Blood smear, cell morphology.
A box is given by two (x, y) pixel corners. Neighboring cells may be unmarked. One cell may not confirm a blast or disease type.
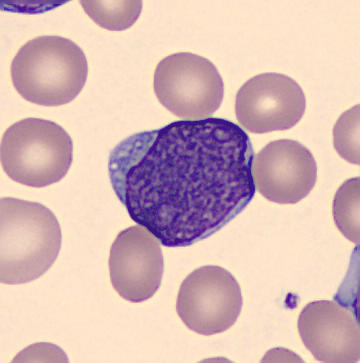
(106, 115)-(258, 248): lymphoblast